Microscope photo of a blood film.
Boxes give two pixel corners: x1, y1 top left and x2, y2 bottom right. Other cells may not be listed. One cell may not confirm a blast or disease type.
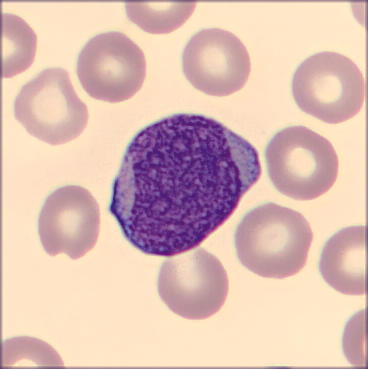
Myeloblast: x1=108 y1=108 x2=258 y2=258